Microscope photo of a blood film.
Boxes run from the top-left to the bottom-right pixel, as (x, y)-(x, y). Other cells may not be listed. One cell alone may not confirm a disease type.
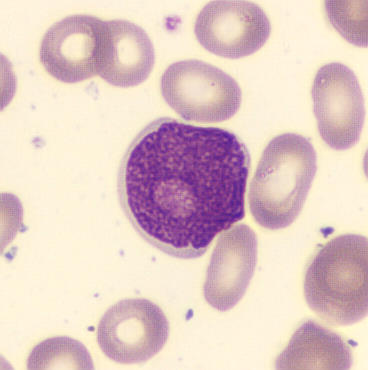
Lymphoblast: (113, 116)-(251, 260)